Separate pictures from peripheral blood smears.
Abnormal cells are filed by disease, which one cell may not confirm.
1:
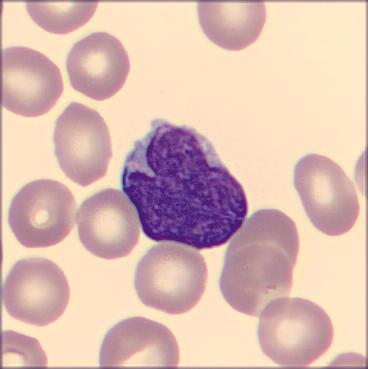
Lymphoblast.
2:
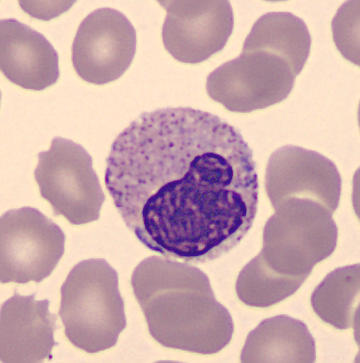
Metamyelocyte.
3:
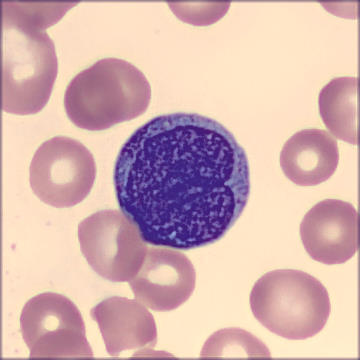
Acute promyelocytic leukemia (AML-M3) cell.